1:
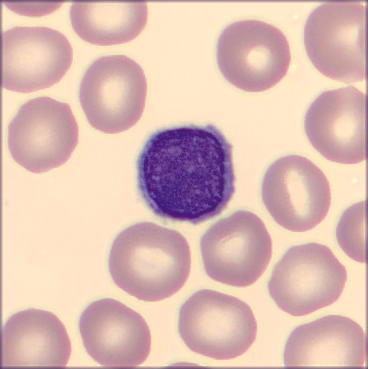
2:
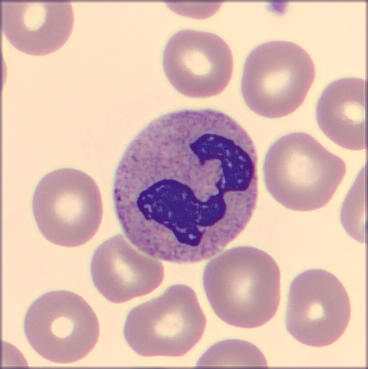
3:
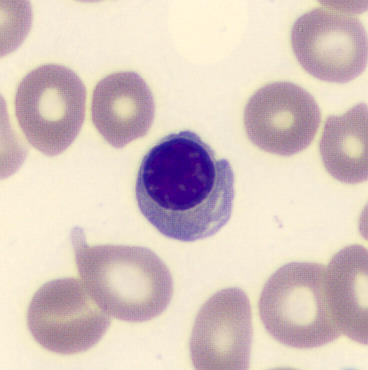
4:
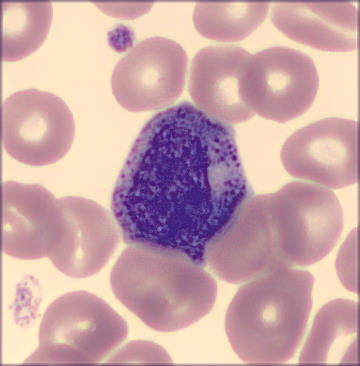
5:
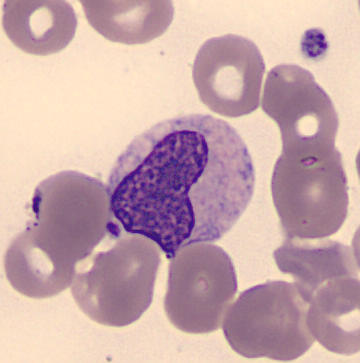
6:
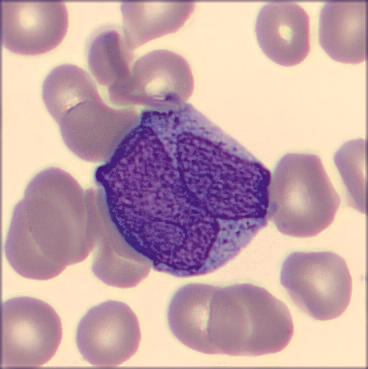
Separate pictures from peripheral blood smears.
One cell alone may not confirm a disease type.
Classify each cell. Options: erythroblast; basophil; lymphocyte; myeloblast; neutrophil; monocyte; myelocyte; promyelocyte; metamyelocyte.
1: lymphocyte
2: neutrophil
3: erythroblast
4: myelocyte
5: metamyelocyte
6: myeloblast